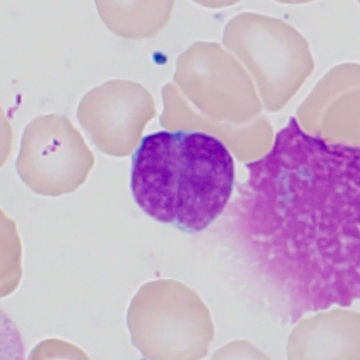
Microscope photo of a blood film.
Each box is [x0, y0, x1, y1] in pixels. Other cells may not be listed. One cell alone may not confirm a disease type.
Follicular lymphoma cell: [126, 127, 238, 241]
Lysed cell: [243, 104, 360, 322]